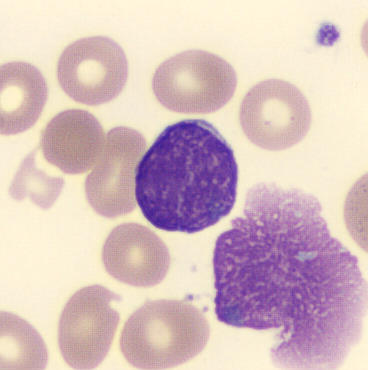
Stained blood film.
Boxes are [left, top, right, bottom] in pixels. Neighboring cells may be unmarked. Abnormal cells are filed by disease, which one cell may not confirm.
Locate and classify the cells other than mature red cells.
Mantle cell lymphoma cell: [133, 117, 242, 234]
Lysed cell: [208, 184, 365, 368]